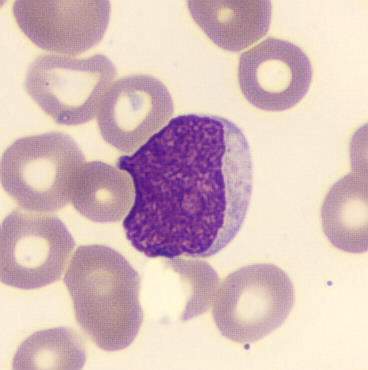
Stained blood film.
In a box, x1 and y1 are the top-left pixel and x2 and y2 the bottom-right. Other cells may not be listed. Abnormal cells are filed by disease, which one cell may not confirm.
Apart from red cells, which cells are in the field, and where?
Myeloblast: x1=118 y1=110 x2=256 y2=261